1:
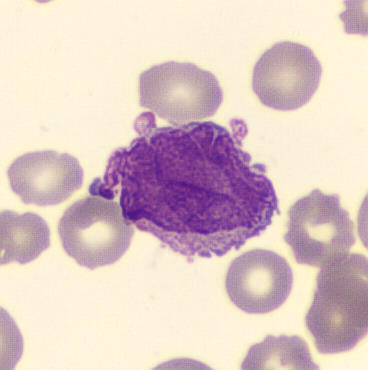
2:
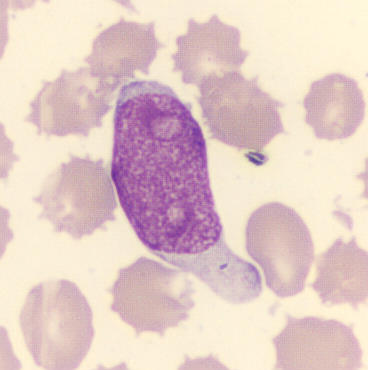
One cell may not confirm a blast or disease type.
Stained blood films; one typed cell per picture, not always from one patient.
1: acute promyelocytic leukemia (AML-M3) cell
2: undifferentiated blast